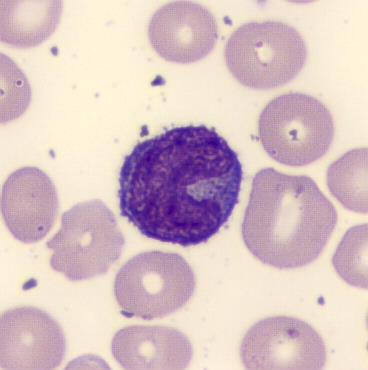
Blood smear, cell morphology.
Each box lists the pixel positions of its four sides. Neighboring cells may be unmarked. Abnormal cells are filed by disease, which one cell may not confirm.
Lymphoblast: left=114, top=121, right=246, bottom=248